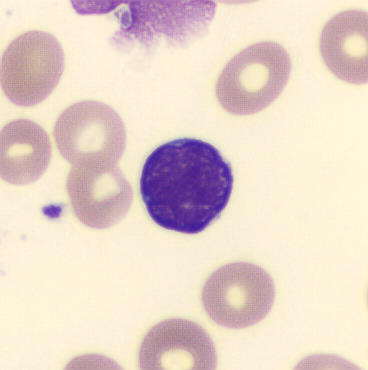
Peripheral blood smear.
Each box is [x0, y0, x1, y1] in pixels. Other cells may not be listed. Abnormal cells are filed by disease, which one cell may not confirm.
Lymphocyte: [136, 131, 233, 233]